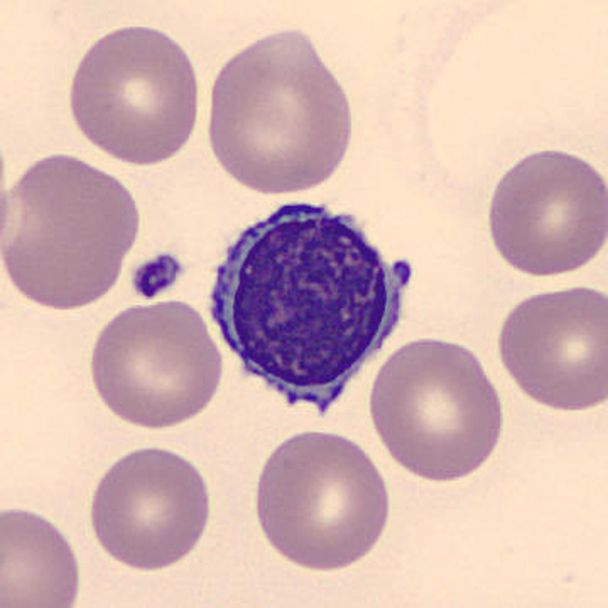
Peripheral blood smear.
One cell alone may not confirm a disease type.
This is a marginal zone lymphoma cell.